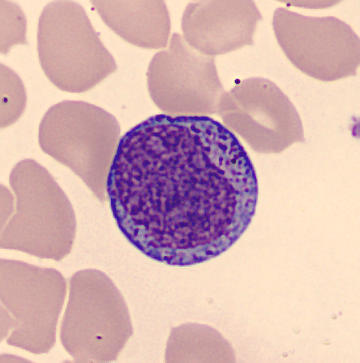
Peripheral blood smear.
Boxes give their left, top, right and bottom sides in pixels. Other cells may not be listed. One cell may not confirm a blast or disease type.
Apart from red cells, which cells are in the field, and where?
Monoblast: left=104, top=113, right=259, bottom=269